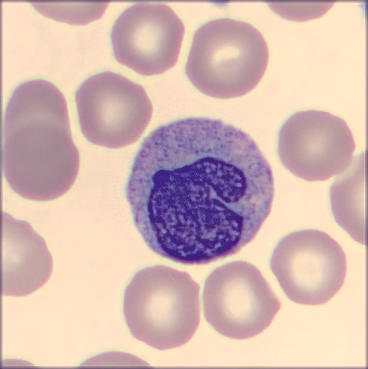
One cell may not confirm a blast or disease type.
Microscope photo of a blood film.
Classified as a monocyte.